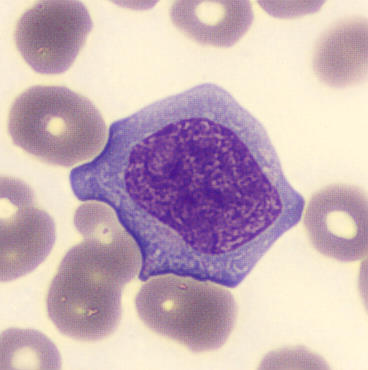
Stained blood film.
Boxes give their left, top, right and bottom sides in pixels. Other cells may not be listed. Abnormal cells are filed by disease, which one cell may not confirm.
Hyperbasophilic/activated lymphocyte: left=76, top=81, right=302, bottom=291